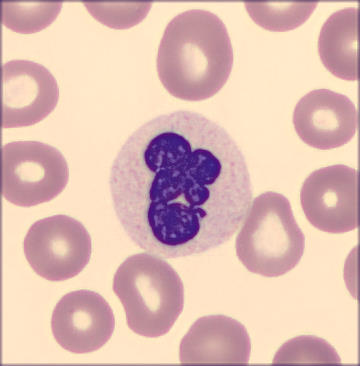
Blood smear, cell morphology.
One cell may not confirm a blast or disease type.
Neutrophil.